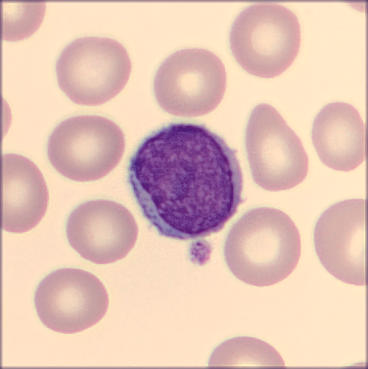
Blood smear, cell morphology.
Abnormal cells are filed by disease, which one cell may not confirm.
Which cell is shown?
The cell is a marginal zone lymphoma cell.